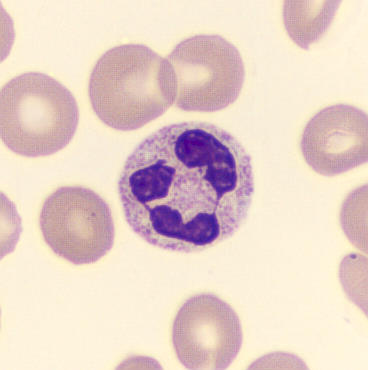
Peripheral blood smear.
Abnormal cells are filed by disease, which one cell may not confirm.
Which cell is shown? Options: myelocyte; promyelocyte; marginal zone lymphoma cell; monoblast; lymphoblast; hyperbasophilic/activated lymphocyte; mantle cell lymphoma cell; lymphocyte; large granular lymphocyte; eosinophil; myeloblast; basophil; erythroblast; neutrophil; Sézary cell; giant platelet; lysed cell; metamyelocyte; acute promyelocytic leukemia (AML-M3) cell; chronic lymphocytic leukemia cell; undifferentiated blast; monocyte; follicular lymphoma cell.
This is a neutrophil.